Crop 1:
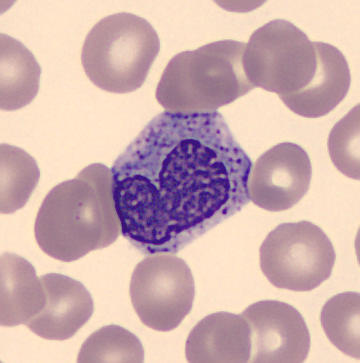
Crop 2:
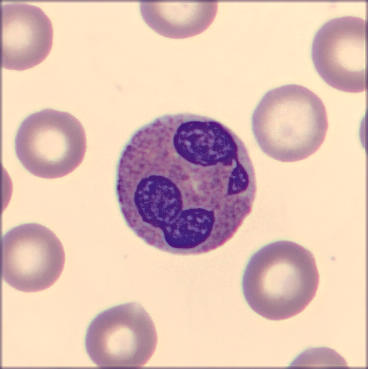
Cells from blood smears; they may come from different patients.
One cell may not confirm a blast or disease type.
Crop 1: metamyelocyte
Crop 2: eosinophil